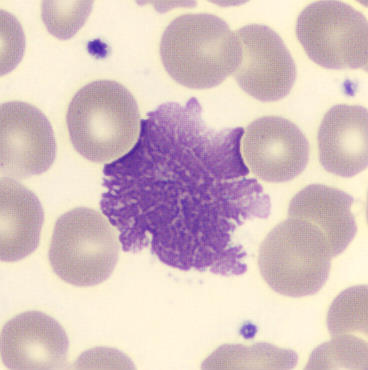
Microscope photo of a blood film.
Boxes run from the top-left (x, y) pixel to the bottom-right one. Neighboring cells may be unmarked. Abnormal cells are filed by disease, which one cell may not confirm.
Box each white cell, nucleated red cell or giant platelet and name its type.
Lysed cell: (96, 100) to (268, 277)